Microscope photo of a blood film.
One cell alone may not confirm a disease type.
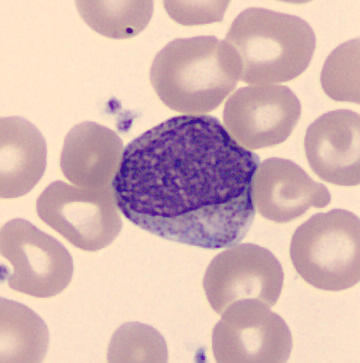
Myelocyte.